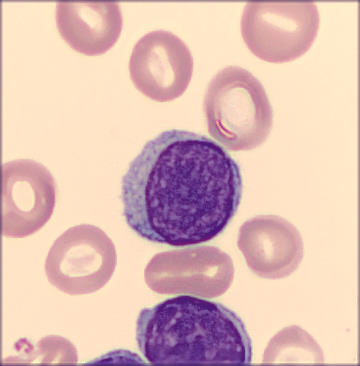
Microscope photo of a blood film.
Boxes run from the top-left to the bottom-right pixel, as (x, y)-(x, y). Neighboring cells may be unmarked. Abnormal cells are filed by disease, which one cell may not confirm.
Chronic lymphocytic leukemia cell: (119, 126)-(243, 248)